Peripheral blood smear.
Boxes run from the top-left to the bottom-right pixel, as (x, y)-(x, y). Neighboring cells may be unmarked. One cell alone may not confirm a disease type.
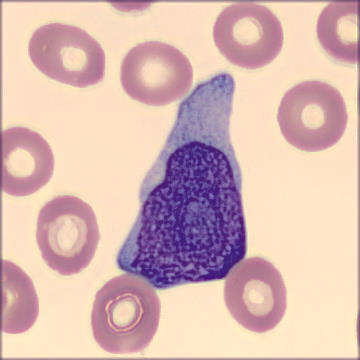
(118, 68)-(247, 292): undifferentiated blast